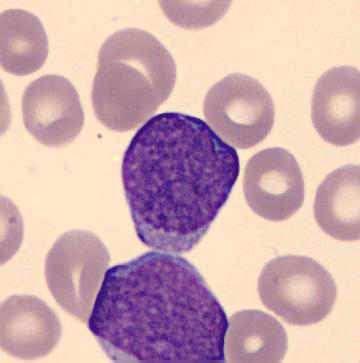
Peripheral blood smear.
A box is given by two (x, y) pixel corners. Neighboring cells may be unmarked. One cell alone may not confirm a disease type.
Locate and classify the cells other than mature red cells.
Lymphoblast: (86, 247)-(228, 363)
Lymphoblast: (117, 111)-(240, 256)